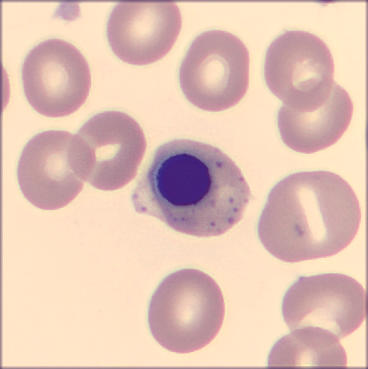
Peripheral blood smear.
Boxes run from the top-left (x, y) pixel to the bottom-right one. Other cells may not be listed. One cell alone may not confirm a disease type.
Erythroblast: (138, 136) to (249, 238)